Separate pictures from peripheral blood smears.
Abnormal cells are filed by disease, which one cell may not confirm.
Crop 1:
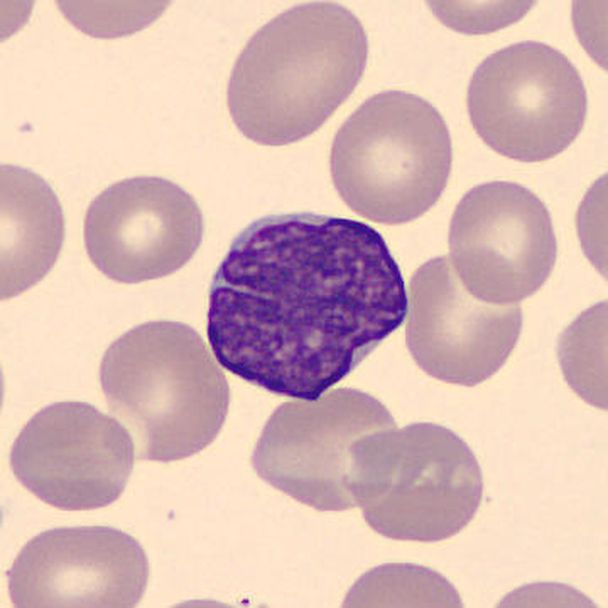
Follicular lymphoma cell.
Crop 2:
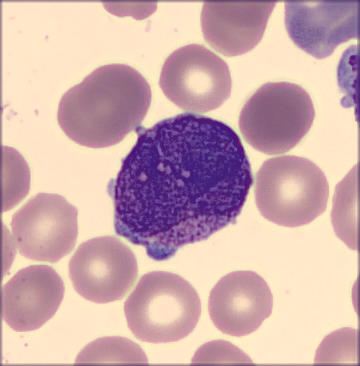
Acute promyelocytic leukemia (AML-M3) cell.
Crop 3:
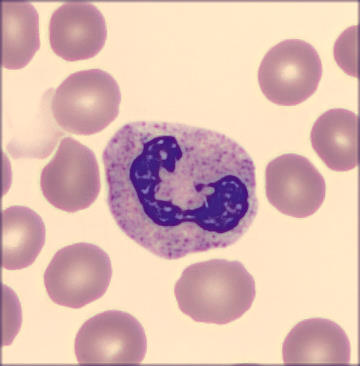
Neutrophil.
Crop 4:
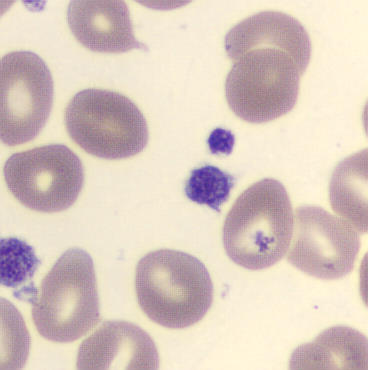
Giant platelet.
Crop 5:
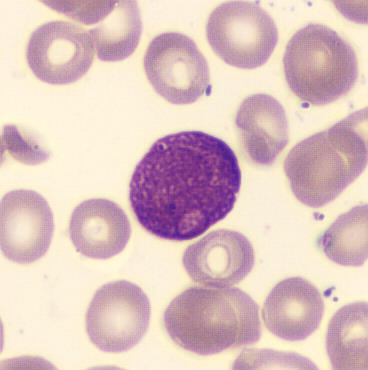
Lymphoblast.
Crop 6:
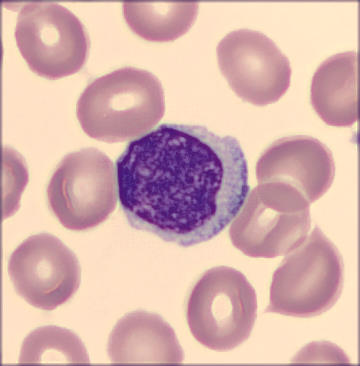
Chronic lymphocytic leukemia cell.
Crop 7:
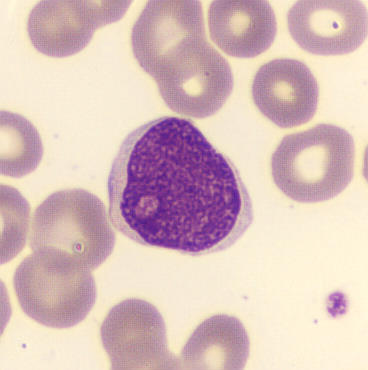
Myeloblast.
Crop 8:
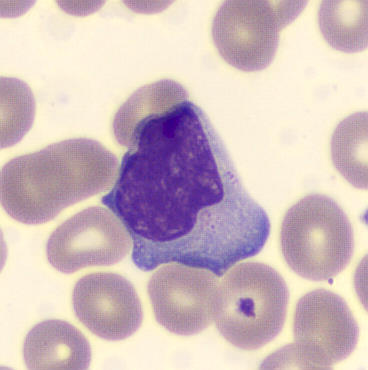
Hyperbasophilic/activated lymphocyte.